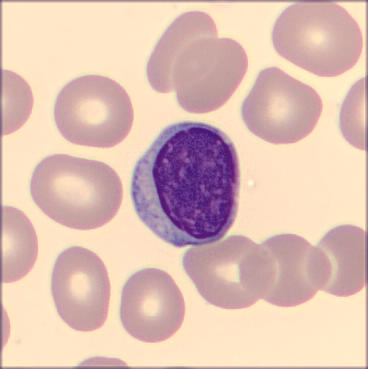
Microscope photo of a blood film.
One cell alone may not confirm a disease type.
Classified as a chronic lymphocytic leukemia cell.